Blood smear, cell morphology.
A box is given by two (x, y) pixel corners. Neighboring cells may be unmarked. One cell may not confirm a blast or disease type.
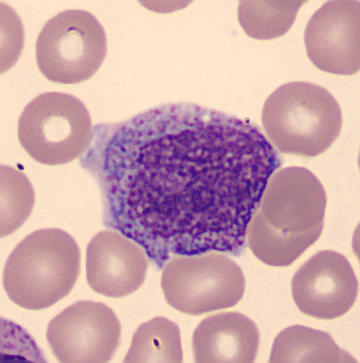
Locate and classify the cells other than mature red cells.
Promyelocyte: (83, 98)-(281, 272)